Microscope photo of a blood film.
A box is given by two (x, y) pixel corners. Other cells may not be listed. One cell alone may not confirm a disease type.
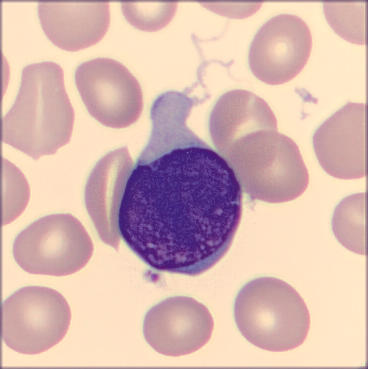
Sézary cell: (110, 122)-(243, 277)